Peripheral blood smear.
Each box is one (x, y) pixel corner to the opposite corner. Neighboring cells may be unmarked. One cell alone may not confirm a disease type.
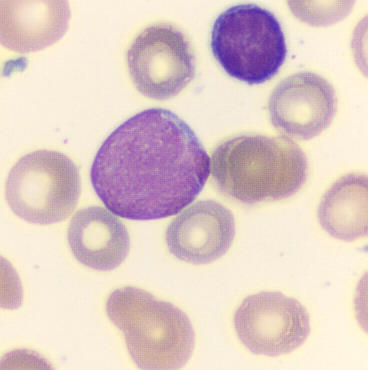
(88, 103) to (213, 222): lymphoblast